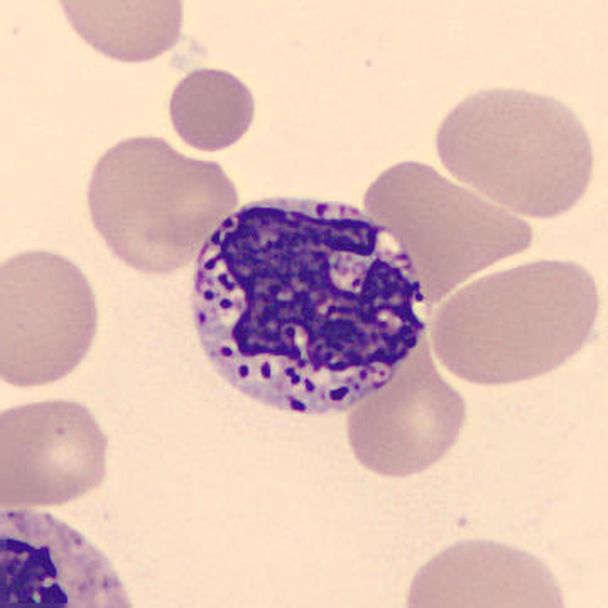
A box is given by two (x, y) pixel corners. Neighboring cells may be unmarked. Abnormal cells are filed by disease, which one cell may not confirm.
Microscope photo of a blood film.
(189, 192)-(426, 420): basophil